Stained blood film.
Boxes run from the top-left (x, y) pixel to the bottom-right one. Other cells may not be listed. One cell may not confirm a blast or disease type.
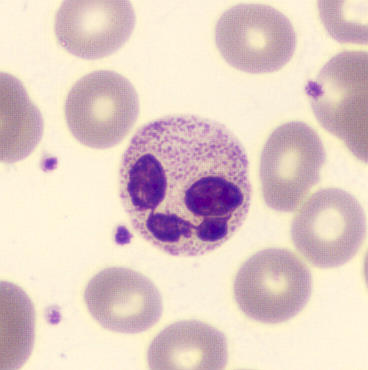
Neutrophil: (117, 112) to (255, 260)